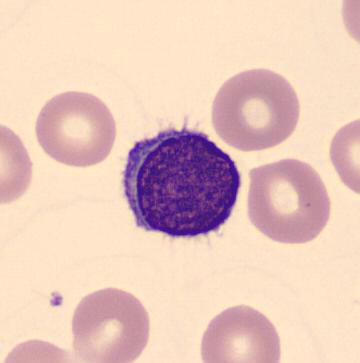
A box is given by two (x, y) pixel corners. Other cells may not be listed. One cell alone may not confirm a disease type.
Blood smear, cell morphology.
Marginal zone lymphoma cell: (121, 125)-(241, 238)